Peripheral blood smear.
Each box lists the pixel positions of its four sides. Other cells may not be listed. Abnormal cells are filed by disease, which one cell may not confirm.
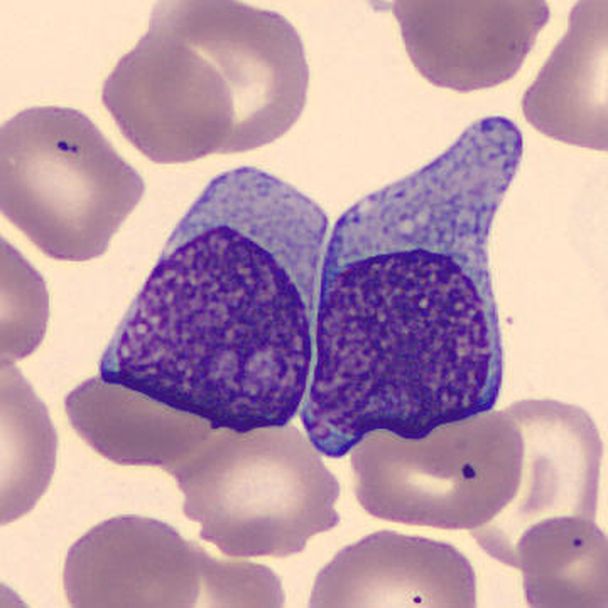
Myeloblast: left=96, top=164, right=329, bottom=449
Myeloblast: left=309, top=116, right=525, bottom=461